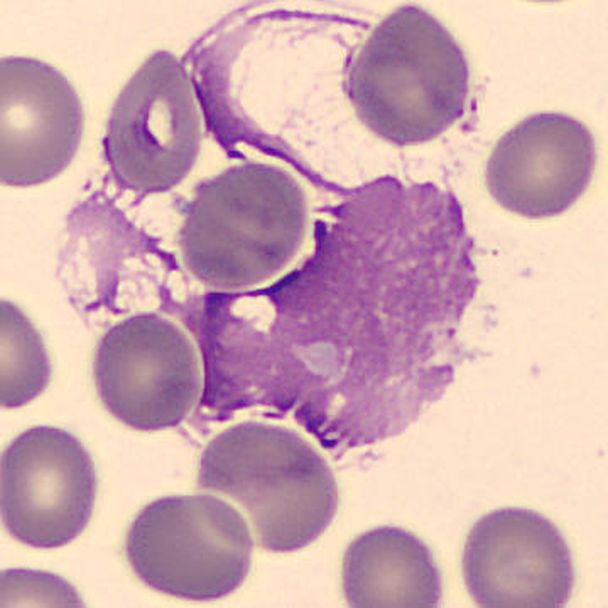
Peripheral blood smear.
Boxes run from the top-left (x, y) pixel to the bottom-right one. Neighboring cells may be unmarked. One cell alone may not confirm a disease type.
Lysed cell: (158, 165) to (506, 509)